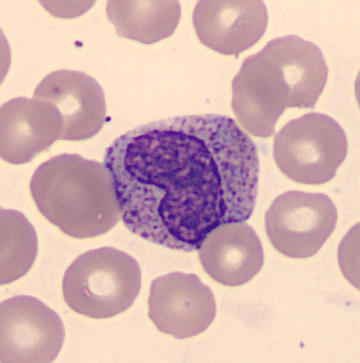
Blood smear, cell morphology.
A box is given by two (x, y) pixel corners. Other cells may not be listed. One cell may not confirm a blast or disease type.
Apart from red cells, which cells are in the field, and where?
Metamyelocyte: (102, 112)-(260, 254)